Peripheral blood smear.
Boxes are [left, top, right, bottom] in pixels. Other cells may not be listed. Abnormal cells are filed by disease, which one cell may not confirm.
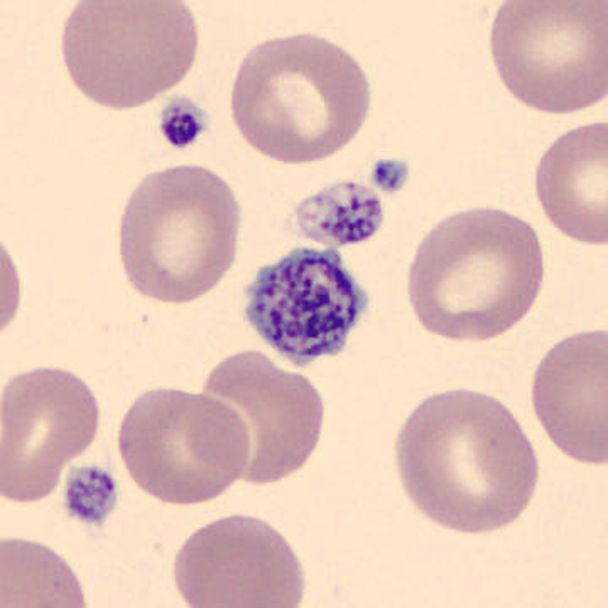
Giant platelet: [244, 254, 367, 360]